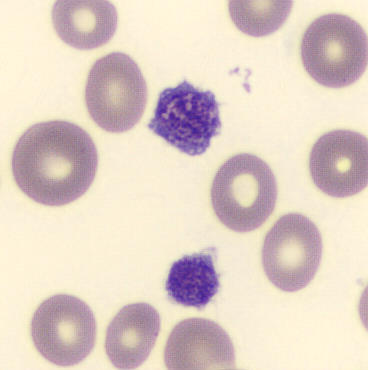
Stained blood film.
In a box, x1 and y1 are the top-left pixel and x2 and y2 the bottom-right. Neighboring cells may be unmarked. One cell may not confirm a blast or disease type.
x1=147 y1=79 x2=222 y2=155: giant platelet